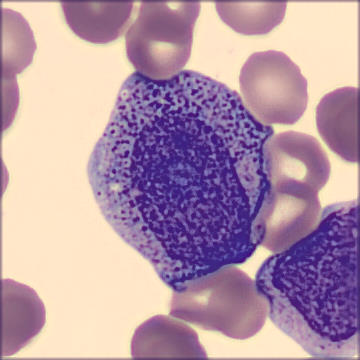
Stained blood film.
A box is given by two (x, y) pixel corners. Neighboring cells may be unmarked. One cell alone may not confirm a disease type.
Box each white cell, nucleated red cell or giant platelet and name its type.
Acute promyelocytic leukemia (AML-M3) cell: (87, 62)-(275, 290)
Acute promyelocytic leukemia (AML-M3) cell: (259, 187)-(344, 360)